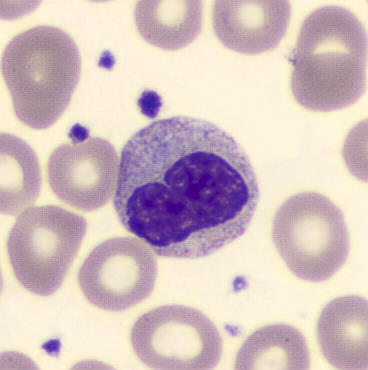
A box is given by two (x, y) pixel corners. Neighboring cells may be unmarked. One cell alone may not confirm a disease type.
Peripheral blood smear.
(111, 114)-(262, 262): metamyelocyte